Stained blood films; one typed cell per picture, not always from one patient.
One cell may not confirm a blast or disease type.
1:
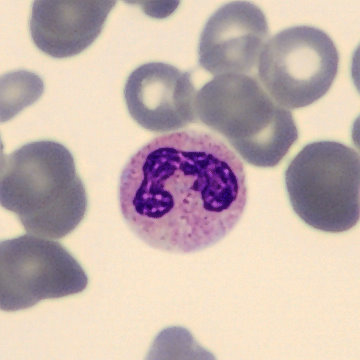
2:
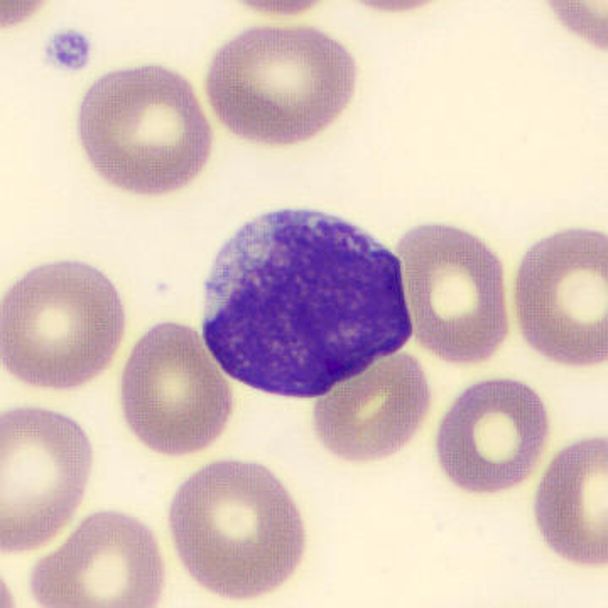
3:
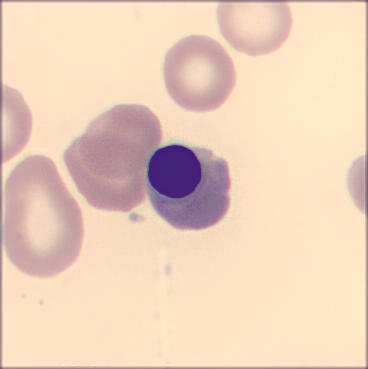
1: neutrophil
2: undifferentiated blast
3: erythroblast